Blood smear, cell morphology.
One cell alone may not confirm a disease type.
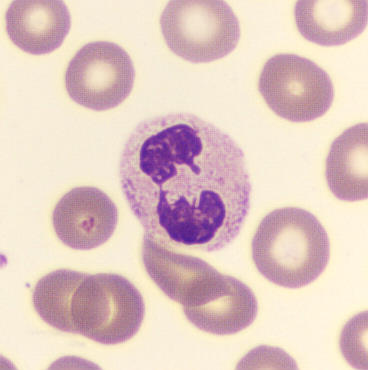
This is a neutrophil.